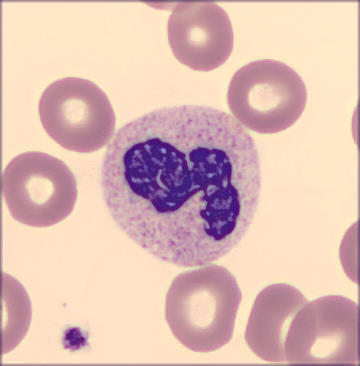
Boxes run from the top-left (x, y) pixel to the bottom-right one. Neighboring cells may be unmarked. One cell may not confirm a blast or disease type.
Stained blood film.
(99, 103) to (261, 268): neutrophil